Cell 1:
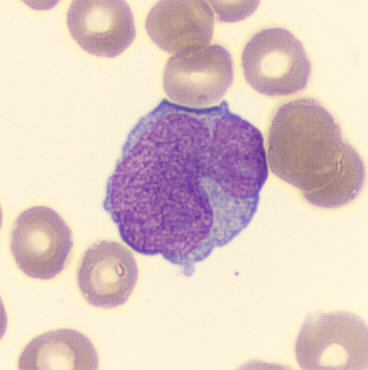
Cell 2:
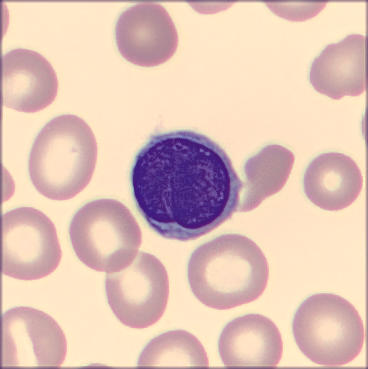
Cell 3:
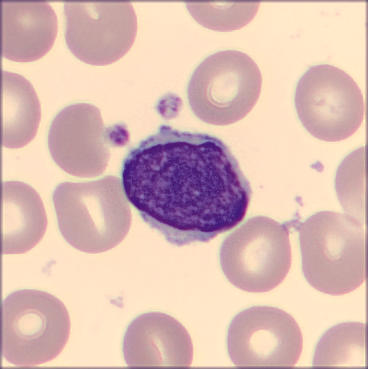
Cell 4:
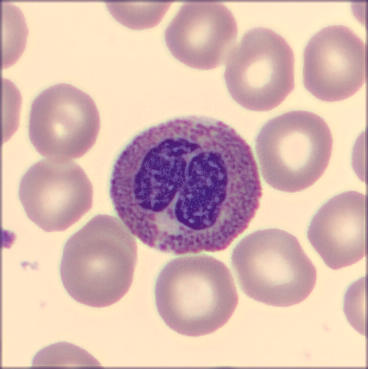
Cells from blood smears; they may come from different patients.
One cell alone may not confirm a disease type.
Cell 1: acute promyelocytic leukemia (AML-M3) cell
Cell 2: Sézary cell
Cell 3: chronic lymphocytic leukemia cell
Cell 4: eosinophil